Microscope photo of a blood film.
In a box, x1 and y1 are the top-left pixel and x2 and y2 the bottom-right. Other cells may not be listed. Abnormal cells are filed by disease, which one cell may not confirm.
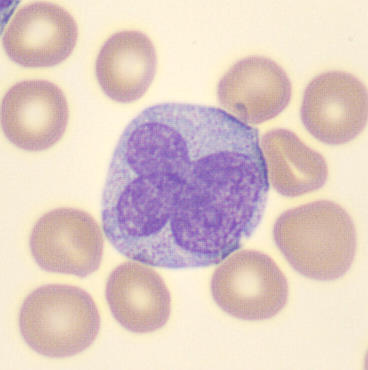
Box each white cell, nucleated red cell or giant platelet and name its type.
Monocyte: x1=94 y1=95 x2=271 y2=269